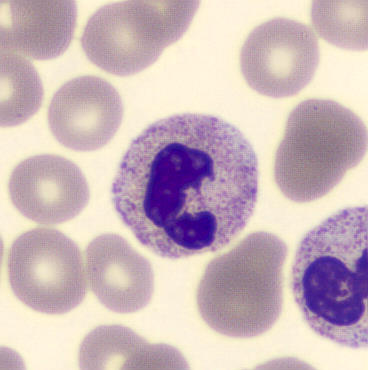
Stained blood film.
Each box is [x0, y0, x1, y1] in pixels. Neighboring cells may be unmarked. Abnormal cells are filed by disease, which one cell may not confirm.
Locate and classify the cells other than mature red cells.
Neutrophil: [110, 110, 262, 261]